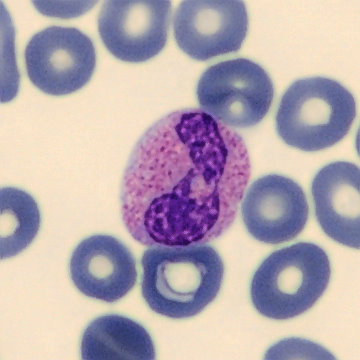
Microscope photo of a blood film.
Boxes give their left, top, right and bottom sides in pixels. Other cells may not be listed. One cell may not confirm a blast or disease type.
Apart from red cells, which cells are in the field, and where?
Neutrophil: left=117, top=105, right=254, bottom=250